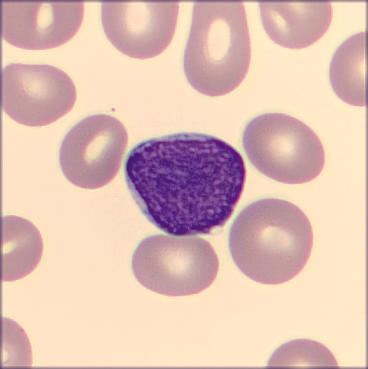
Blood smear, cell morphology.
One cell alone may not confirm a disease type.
Lymphoblast.